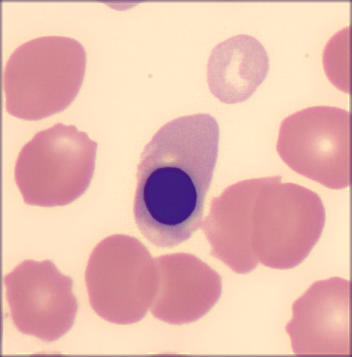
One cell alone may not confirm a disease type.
Stained blood film.
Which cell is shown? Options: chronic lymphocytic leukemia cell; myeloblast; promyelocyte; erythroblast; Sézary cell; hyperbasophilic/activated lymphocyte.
Erythroblast.